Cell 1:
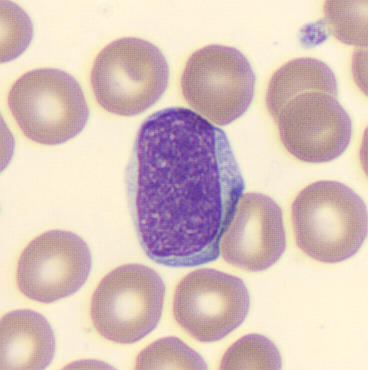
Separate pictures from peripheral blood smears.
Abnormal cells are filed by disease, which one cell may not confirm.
Lymphoblast.
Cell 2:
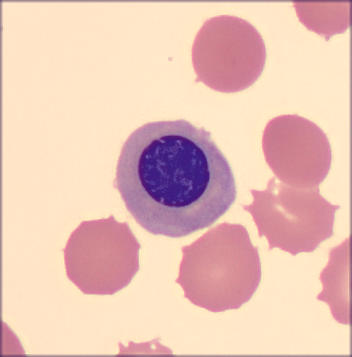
Erythroblast.
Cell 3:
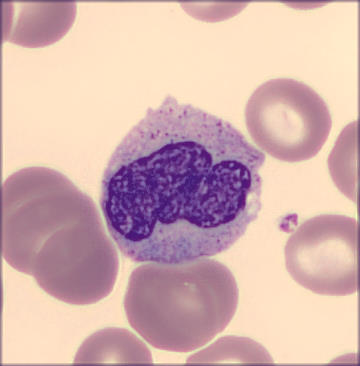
Monocyte.
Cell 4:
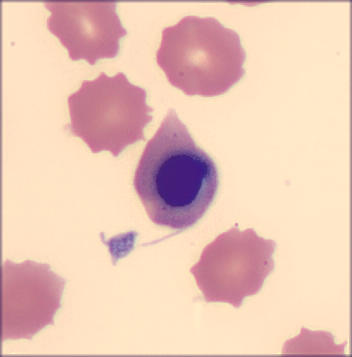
Erythroblast.